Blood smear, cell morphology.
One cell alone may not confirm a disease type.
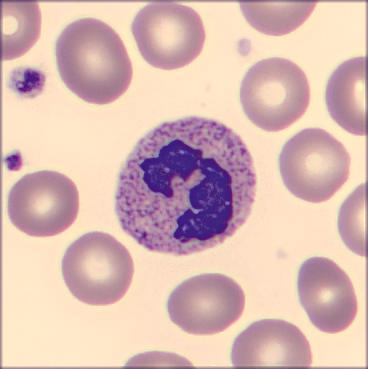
Classified as a neutrophil.